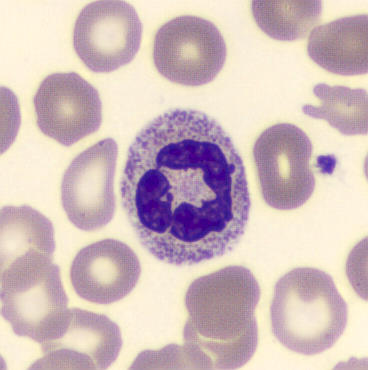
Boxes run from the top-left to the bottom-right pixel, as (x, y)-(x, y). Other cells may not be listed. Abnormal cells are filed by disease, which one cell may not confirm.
Stained blood film.
(119, 106)-(255, 268): neutrophil